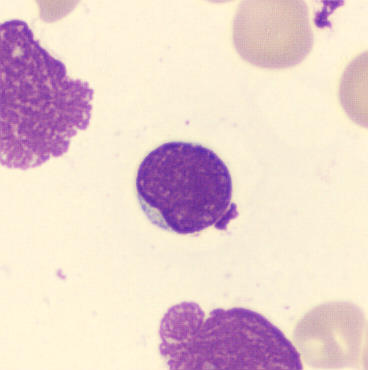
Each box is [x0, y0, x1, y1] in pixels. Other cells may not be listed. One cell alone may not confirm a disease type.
Peripheral blood smear.
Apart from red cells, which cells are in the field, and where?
3 cells are marked: lysed cell (2) and follicular lymphoma cell (1).
Lysed cell: [5, 16, 82, 175]
Follicular lymphoma cell: [132, 137, 238, 238]
Lysed cell: [140, 286, 293, 370]